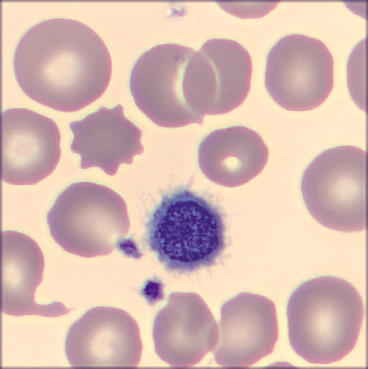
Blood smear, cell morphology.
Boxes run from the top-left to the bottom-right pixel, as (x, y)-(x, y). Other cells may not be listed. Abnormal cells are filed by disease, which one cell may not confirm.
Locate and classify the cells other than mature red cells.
Giant platelet: (144, 188)-(227, 275)